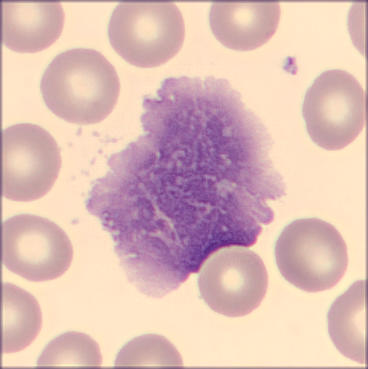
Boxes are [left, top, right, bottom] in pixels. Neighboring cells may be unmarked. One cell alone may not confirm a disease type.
Peripheral blood smear.
Lysed cell: [90, 78, 281, 294]